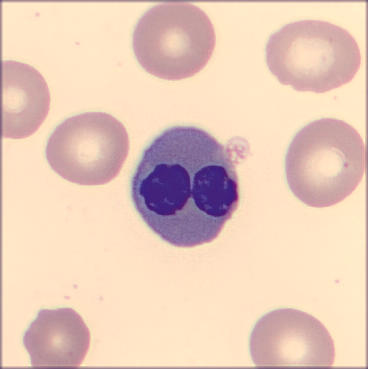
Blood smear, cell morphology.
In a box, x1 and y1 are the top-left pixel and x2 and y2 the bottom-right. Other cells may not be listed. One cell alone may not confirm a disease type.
x1=129 y1=123 x2=241 y2=248: erythroblast